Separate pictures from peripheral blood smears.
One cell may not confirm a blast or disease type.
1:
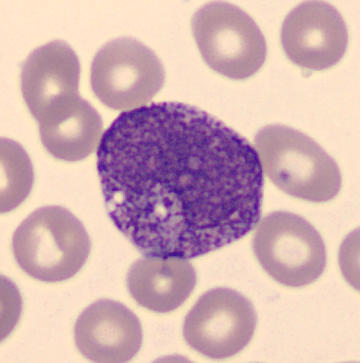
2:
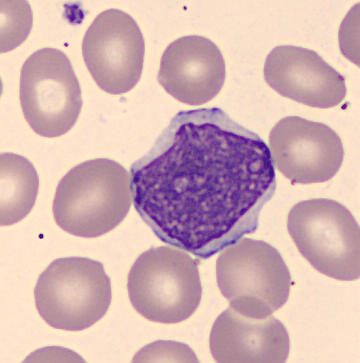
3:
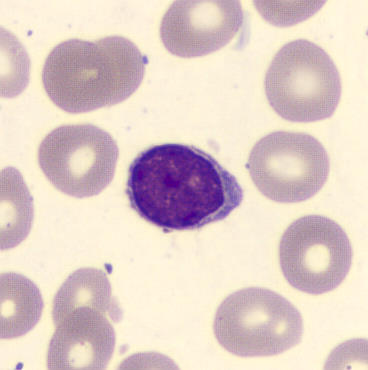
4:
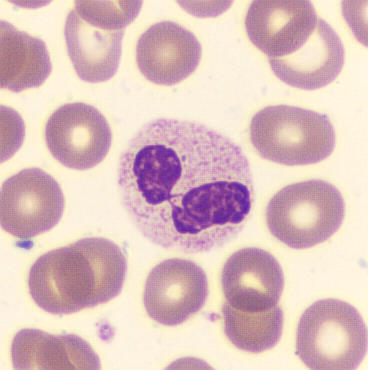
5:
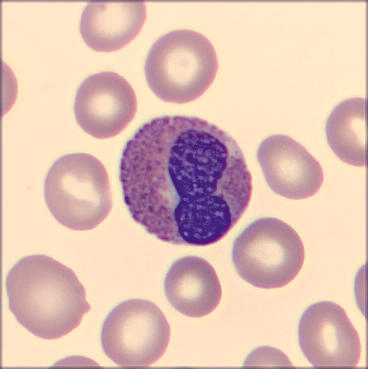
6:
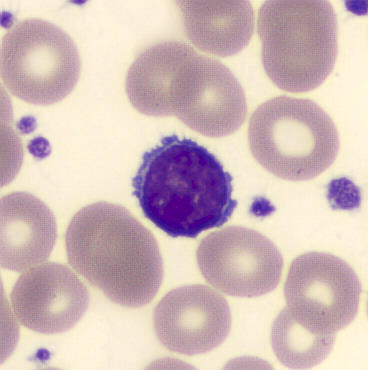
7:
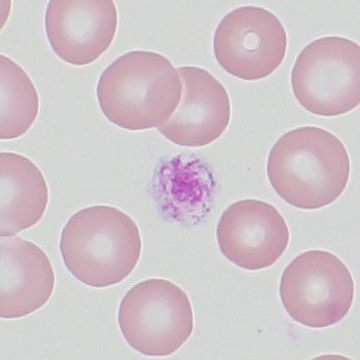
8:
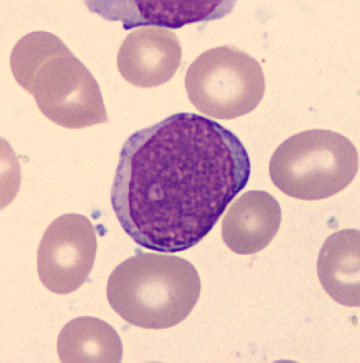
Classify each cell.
1: promyelocyte
2: mantle cell lymphoma cell
3: lymphocyte
4: neutrophil
5: eosinophil
6: lymphocyte
7: giant platelet
8: myeloblast